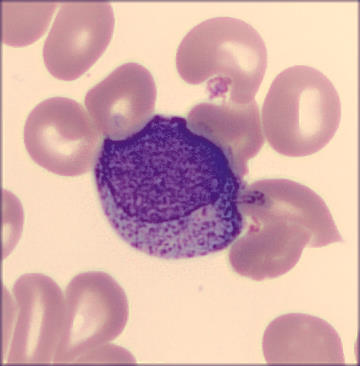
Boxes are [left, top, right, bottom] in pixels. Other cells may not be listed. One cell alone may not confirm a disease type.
Peripheral blood smear.
[91, 114, 246, 261]: myelocyte